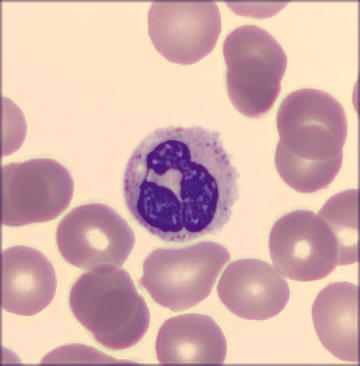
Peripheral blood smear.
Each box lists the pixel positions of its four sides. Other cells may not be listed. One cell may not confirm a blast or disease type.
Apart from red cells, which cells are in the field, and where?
Neutrophil: left=123, top=123, right=238, bottom=245